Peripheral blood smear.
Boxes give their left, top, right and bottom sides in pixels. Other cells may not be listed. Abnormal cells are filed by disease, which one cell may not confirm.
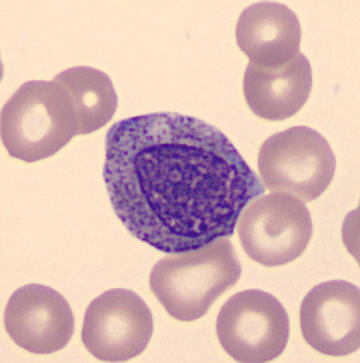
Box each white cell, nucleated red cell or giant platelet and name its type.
Myelocyte: left=101, top=109, right=261, bottom=255